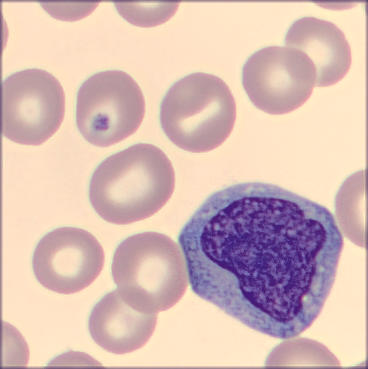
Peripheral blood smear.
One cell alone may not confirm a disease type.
This is a monocyte.